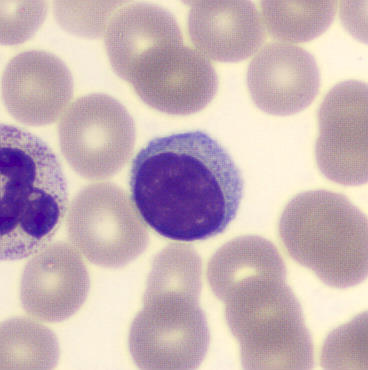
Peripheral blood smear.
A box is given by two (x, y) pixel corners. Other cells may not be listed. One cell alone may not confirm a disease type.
Lymphocyte: (128, 126)-(245, 242)